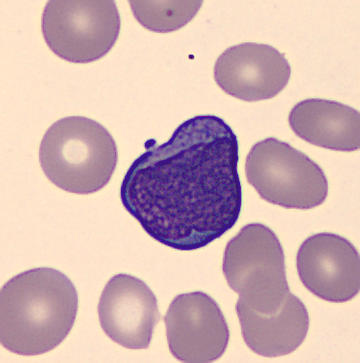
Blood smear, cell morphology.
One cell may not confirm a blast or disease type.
This is a myeloblast.